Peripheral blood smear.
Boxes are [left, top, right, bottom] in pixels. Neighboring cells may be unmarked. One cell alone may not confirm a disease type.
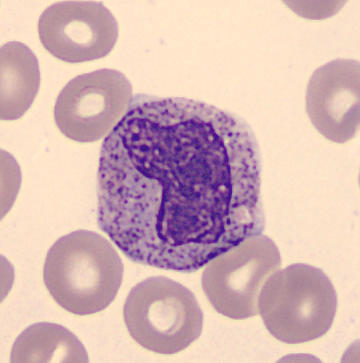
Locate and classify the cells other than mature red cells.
Metamyelocyte: [93, 91, 264, 274]